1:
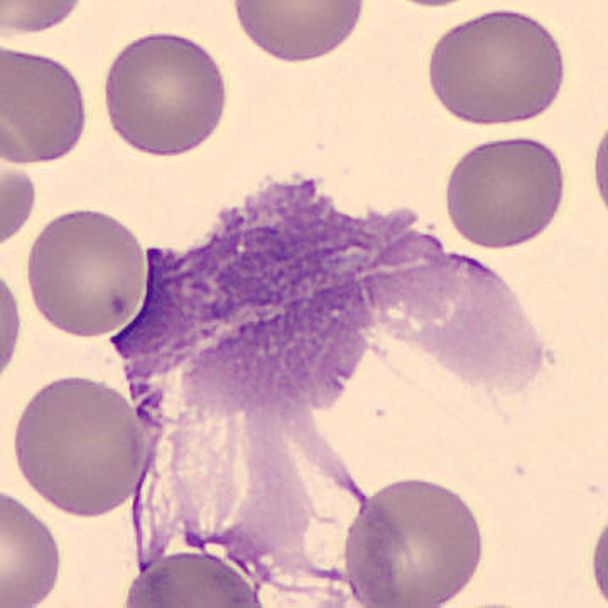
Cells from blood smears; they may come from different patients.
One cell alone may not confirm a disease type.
Lysed cell.
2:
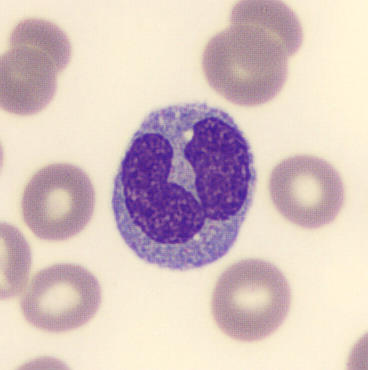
Monocyte.